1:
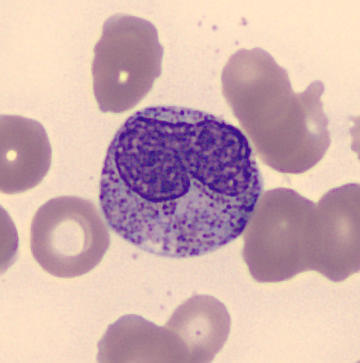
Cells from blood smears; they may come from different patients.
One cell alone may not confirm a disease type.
Metamyelocyte.
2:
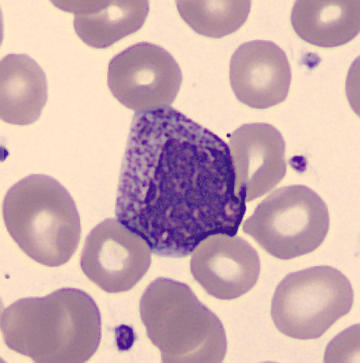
Myelocyte.
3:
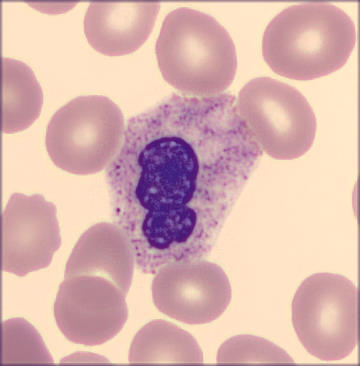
Neutrophil.
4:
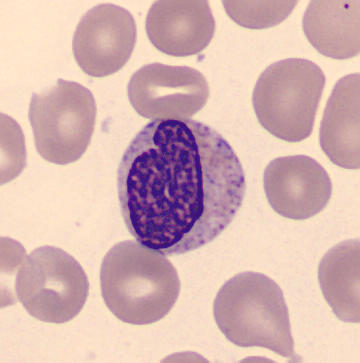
Metamyelocyte.
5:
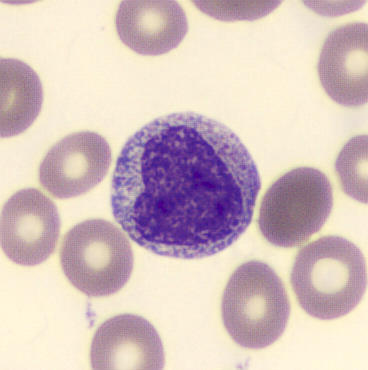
Myelocyte.
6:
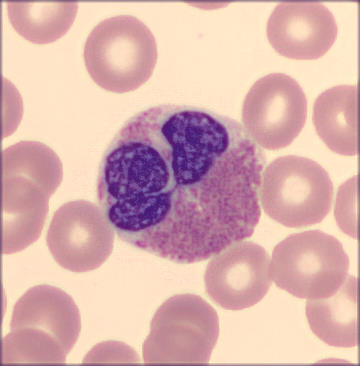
Eosinophil.
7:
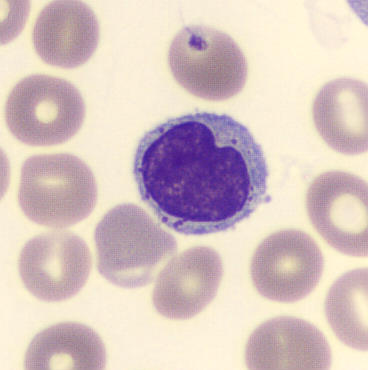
Lymphocyte.
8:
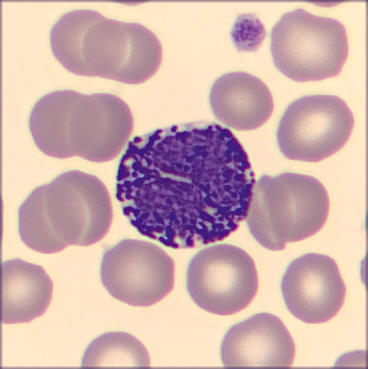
Basophil.